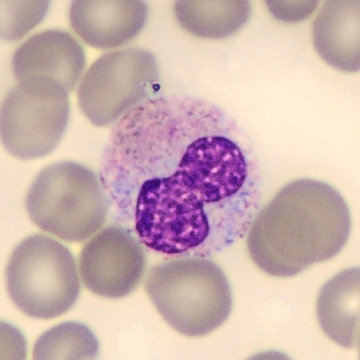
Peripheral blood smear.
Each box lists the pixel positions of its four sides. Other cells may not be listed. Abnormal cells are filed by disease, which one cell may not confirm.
left=97, top=91, right=265, bottom=260: neutrophil